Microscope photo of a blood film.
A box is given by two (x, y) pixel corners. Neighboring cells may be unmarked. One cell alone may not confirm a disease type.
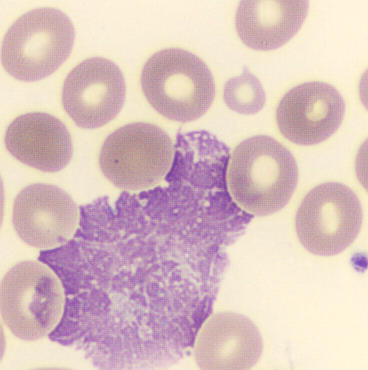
Lysed cell: (43, 140)-(249, 370)